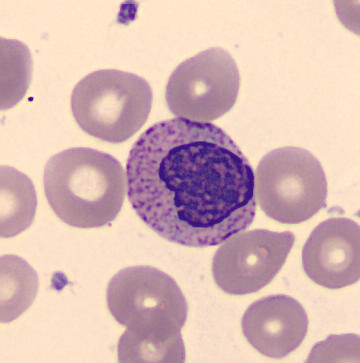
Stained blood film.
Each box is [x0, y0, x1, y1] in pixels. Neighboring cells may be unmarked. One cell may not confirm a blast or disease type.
Metamyelocyte: [124, 115, 257, 250]